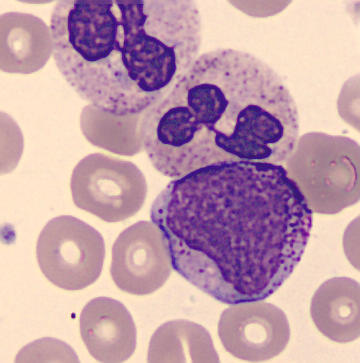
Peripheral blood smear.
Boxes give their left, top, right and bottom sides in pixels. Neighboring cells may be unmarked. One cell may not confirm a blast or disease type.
left=149, top=157, right=313, bottom=304: myelocyte